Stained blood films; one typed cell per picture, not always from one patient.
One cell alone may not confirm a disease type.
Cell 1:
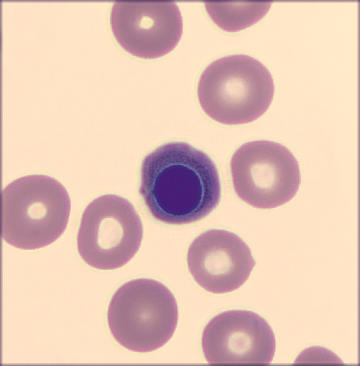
Erythroblast.
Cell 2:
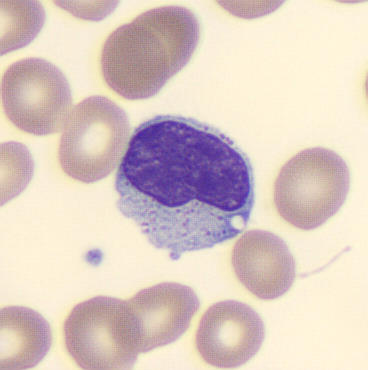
Large granular lymphocyte.
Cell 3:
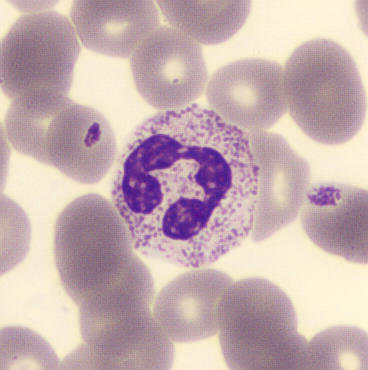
Neutrophil.
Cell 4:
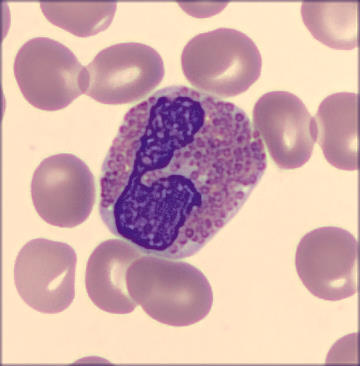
Eosinophil.
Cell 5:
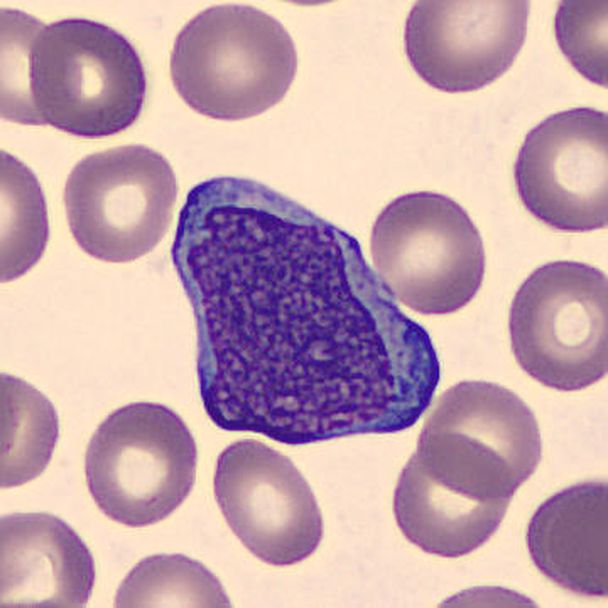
Myeloblast.
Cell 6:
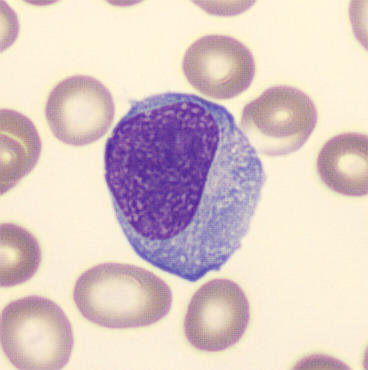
Hyperbasophilic/activated lymphocyte.
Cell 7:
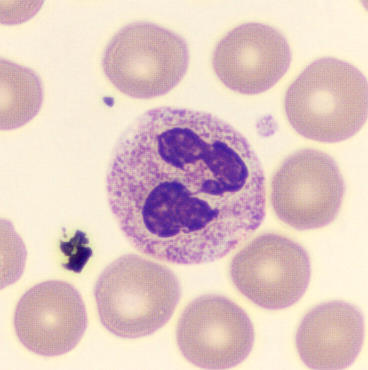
Neutrophil.
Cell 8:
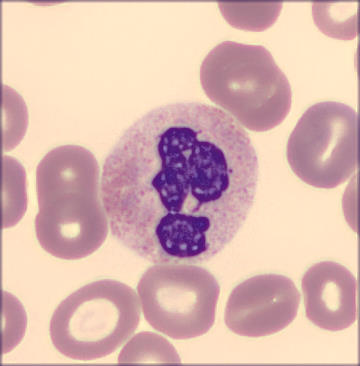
Neutrophil.